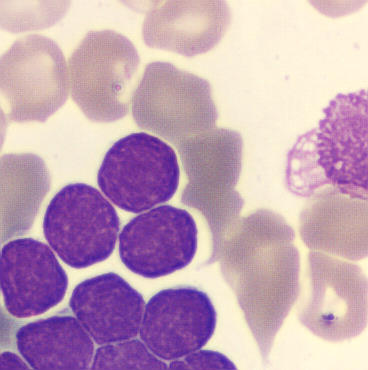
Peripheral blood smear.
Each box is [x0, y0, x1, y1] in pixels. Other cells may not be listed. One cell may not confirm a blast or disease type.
4 cells are marked: follicular lymphoma cell (4).
[42, 171, 129, 287]: follicular lymphoma cell
[59, 266, 137, 356]: follicular lymphoma cell
[96, 131, 180, 213]: follicular lymphoma cell
[118, 208, 197, 277]: follicular lymphoma cell